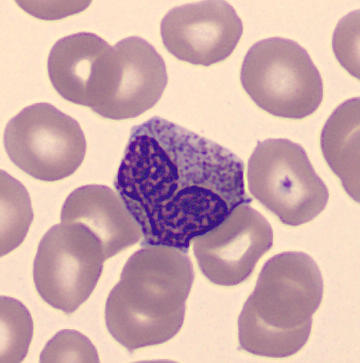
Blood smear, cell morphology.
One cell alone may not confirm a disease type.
Cell type: metamyelocyte.